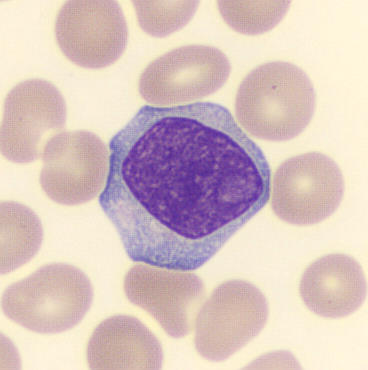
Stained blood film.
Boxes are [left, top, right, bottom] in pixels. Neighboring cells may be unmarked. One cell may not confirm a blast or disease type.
Hyperbasophilic/activated lymphocyte: [96, 99, 274, 273]